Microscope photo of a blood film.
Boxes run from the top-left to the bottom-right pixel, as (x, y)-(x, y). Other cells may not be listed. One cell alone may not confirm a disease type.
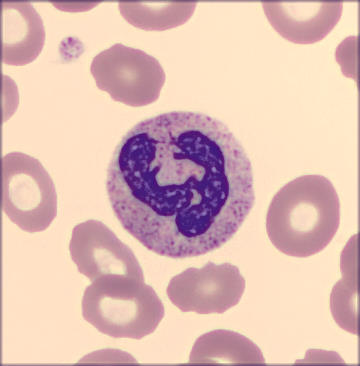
Neutrophil: (103, 109)-(253, 260)